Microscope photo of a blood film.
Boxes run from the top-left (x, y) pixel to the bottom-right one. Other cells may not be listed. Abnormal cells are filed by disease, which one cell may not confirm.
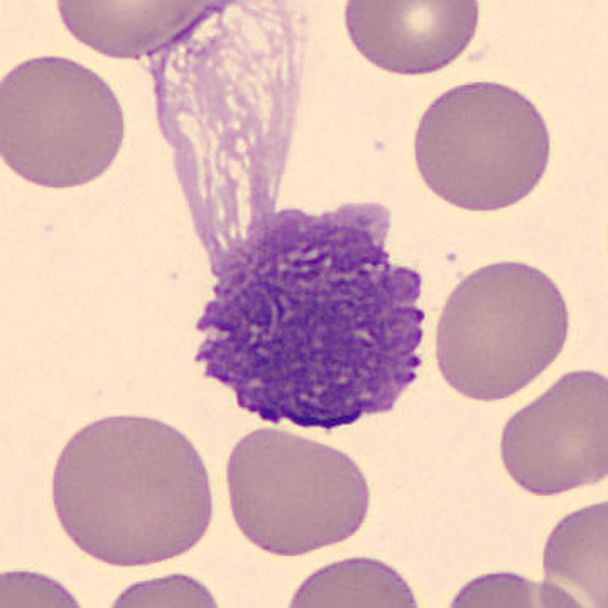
Lysed cell: (194, 202) to (426, 434)